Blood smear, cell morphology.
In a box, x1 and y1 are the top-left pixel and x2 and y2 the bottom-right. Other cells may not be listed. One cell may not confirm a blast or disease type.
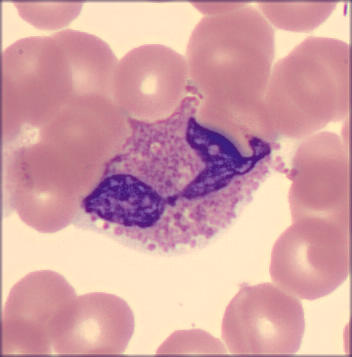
x1=79 y1=89 x2=278 y2=261: eosinophil